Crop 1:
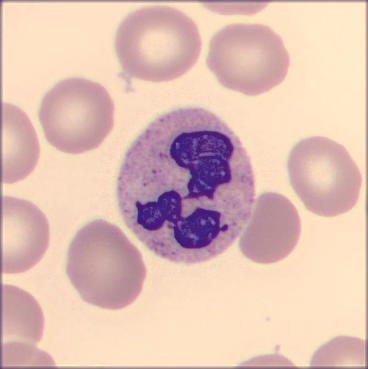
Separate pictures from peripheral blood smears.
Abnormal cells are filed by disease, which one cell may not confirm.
Neutrophil.
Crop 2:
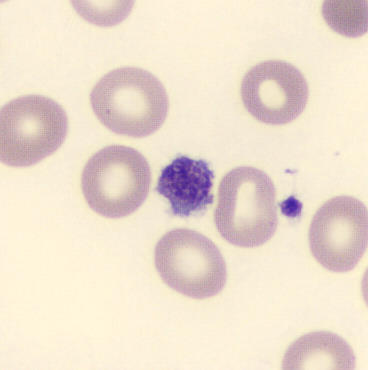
Giant platelet.